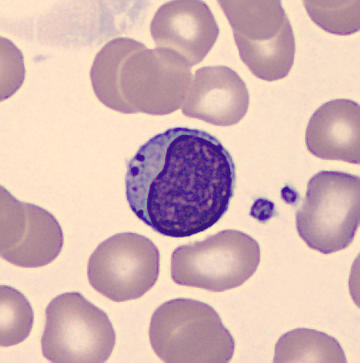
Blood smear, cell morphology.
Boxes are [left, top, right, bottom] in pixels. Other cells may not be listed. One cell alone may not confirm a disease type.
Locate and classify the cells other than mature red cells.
Large granular lymphocyte: [124, 124, 238, 238]